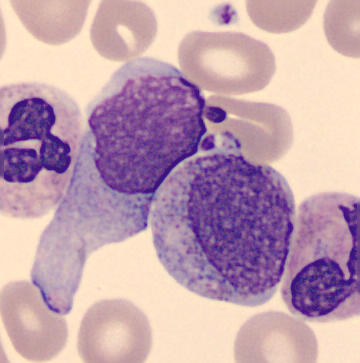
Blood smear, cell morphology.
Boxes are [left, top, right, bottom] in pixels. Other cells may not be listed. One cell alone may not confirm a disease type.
[72, 56, 200, 210]: monocyte
[150, 147, 294, 307]: monocyte